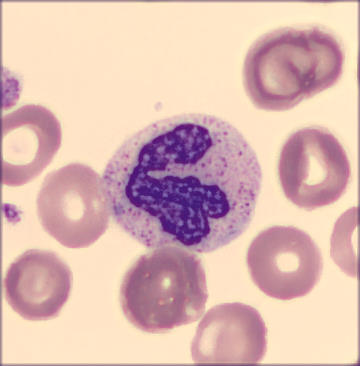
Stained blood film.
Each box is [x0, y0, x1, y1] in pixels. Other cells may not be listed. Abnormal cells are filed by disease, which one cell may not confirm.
Neutrophil: [100, 112, 262, 257]